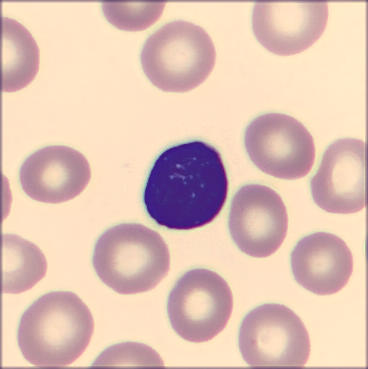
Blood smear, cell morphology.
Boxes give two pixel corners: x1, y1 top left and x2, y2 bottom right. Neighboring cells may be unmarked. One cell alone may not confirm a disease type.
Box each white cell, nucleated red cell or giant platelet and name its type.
Lymphoblast: x1=141 y1=136 x2=228 y2=229